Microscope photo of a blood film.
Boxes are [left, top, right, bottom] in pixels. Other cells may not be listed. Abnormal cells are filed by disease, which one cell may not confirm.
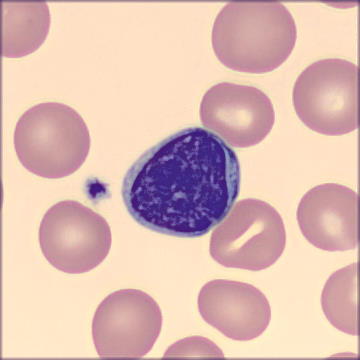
[121, 124, 242, 238]: chronic lymphocytic leukemia cell